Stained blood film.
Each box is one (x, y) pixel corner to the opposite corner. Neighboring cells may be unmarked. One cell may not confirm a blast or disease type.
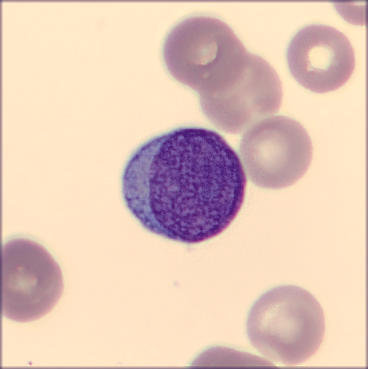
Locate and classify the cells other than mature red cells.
Myeloblast: (119, 124) to (248, 245)